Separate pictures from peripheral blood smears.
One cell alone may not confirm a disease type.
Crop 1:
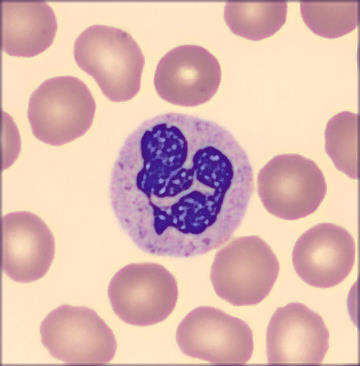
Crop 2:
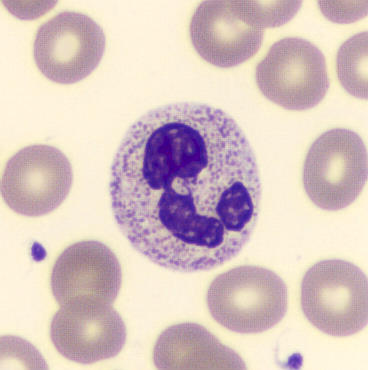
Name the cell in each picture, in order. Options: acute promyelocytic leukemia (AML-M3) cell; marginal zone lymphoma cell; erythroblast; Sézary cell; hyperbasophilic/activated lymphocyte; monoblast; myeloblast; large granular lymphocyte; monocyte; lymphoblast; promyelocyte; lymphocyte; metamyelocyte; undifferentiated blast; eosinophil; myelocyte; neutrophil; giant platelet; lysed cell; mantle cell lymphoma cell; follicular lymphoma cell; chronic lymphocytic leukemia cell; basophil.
Crop 1: neutrophil
Crop 2: neutrophil